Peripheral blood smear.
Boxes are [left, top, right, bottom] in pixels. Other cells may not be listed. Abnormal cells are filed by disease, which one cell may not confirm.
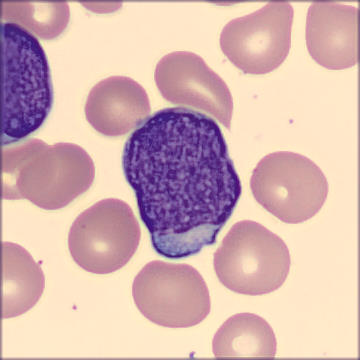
[121, 105, 243, 258]: undifferentiated blast